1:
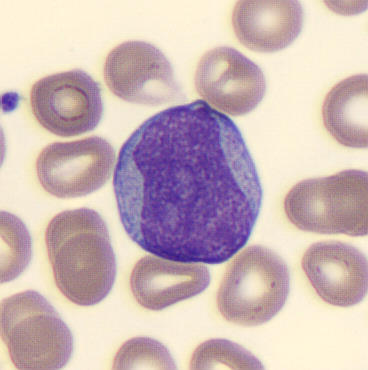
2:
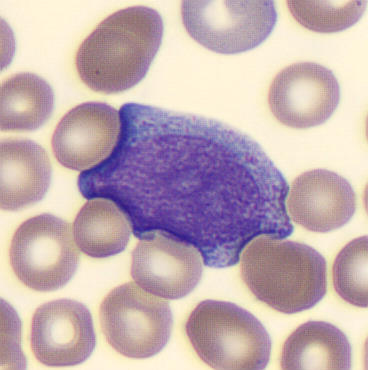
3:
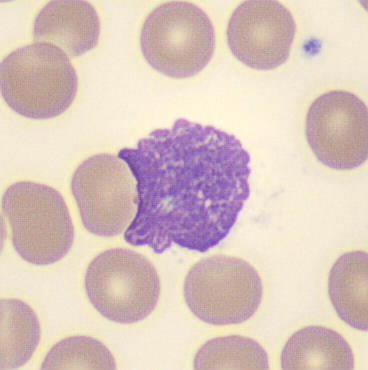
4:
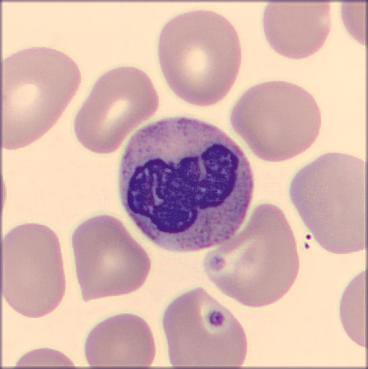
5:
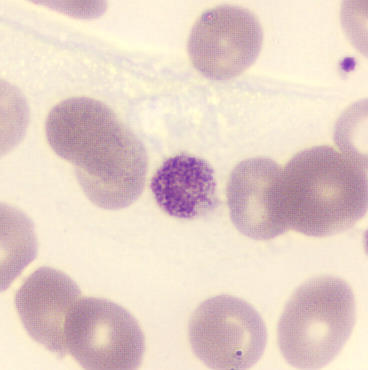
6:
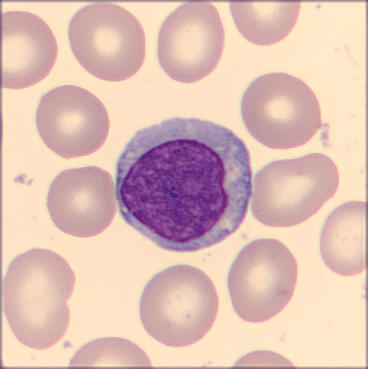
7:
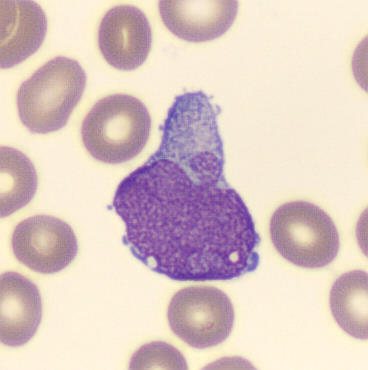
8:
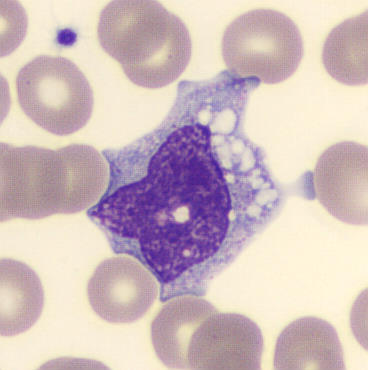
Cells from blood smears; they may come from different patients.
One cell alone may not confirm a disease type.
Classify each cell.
1: myeloblast
2: myeloblast
3: lysed cell
4: neutrophil
5: giant platelet
6: hyperbasophilic/activated lymphocyte
7: undifferentiated blast
8: monocyte